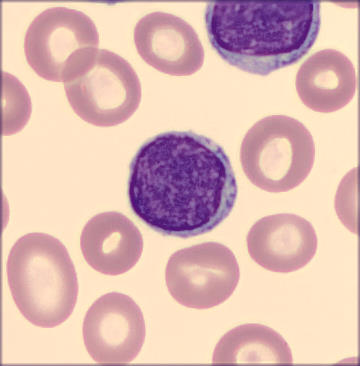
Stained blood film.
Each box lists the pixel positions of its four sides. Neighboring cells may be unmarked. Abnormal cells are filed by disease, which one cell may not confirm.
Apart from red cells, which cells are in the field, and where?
Chronic lymphocytic leukemia cell: left=125, top=128, right=238, bottom=238
Chronic lymphocytic leukemia cell: left=205, top=1, right=324, bottom=75